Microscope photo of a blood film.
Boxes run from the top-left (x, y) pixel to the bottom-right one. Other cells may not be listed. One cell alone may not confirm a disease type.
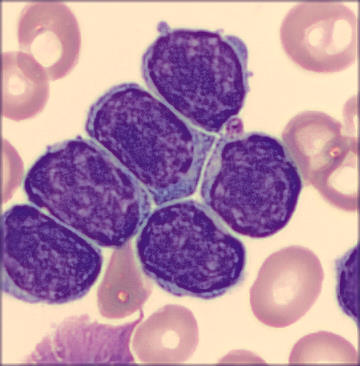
Chronic lymphocytic leukemia cell: (0, 204) to (100, 306)
Chronic lymphocytic leukemia cell: (25, 136) to (144, 246)
Chronic lymphocytic leukemia cell: (136, 199) to (245, 300)
Chronic lymphocytic leukemia cell: (141, 24) to (251, 132)
Chronic lymphocytic leukemia cell: (200, 123) to (301, 238)
5 cells are marked: chronic lymphocytic leukemia cell (5).